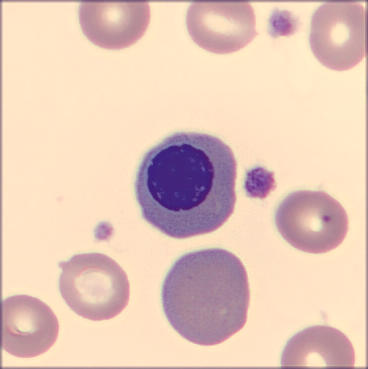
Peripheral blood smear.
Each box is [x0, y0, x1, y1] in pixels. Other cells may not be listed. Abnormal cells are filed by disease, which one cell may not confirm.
Erythroblast: [134, 127, 237, 239]